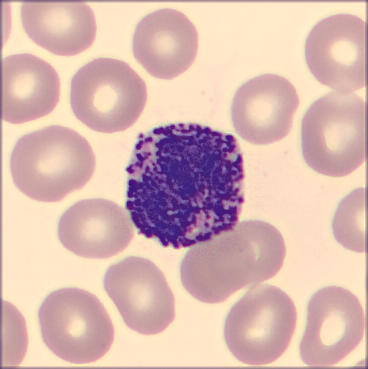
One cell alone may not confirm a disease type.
Microscope photo of a blood film.
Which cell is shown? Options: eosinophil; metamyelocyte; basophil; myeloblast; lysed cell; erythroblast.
Basophil.